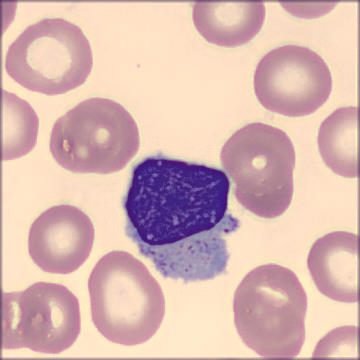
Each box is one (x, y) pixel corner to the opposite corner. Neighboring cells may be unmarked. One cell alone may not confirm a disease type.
Stained blood film.
Large granular lymphocyte: (122, 151) to (237, 283)